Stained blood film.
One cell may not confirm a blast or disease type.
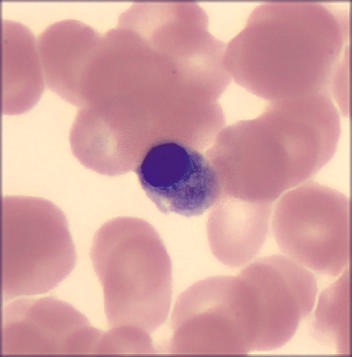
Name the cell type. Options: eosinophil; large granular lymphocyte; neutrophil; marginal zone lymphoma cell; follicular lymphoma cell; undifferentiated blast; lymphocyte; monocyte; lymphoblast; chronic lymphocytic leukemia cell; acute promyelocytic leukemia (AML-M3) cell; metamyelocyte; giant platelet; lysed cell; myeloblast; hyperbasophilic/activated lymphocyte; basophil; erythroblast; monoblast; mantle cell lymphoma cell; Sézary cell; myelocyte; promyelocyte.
Erythroblast.